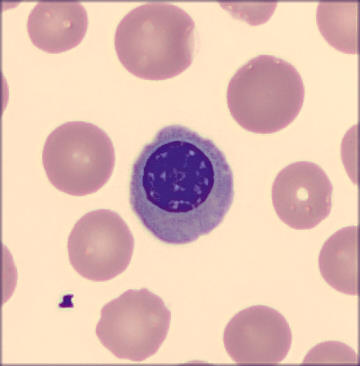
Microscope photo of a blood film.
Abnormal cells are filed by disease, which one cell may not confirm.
Erythroblast.